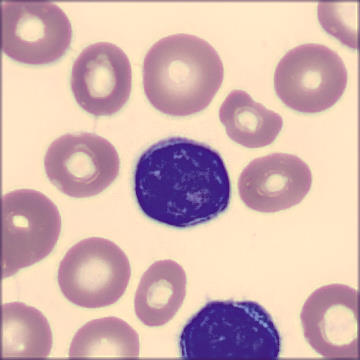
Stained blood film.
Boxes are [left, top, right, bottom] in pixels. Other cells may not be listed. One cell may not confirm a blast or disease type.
Lymphocyte: [131, 133, 232, 230]